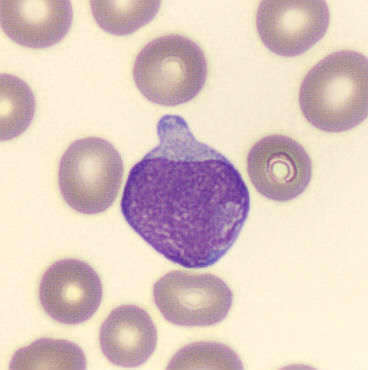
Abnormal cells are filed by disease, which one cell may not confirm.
Peripheral blood smear.
Cell type: undifferentiated blast.